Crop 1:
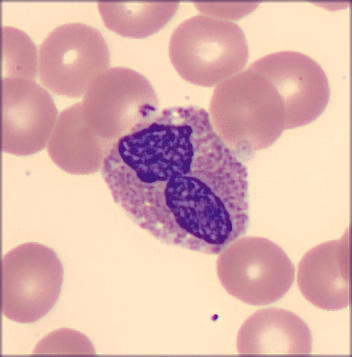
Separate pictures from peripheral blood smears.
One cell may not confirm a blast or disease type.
Eosinophil.
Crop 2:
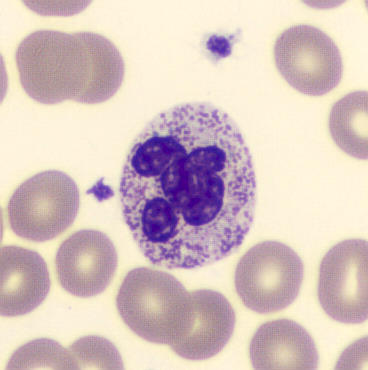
Neutrophil.